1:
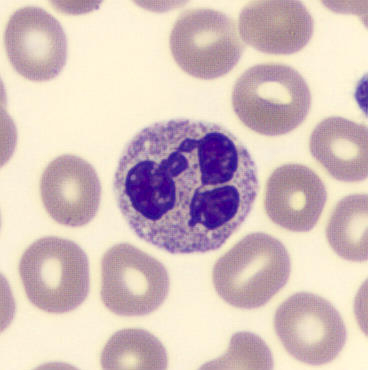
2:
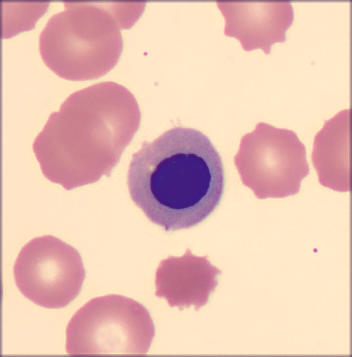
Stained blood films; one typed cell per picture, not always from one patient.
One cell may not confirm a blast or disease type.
1: neutrophil
2: erythroblast